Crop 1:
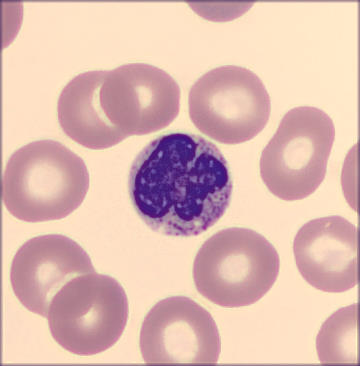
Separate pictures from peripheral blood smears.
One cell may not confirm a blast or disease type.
Neutrophil.
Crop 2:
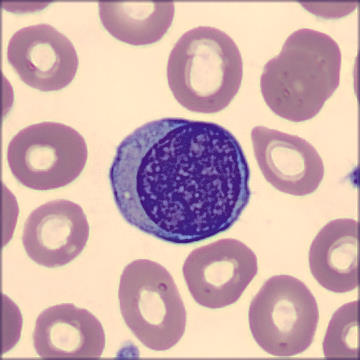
Mantle cell lymphoma cell.
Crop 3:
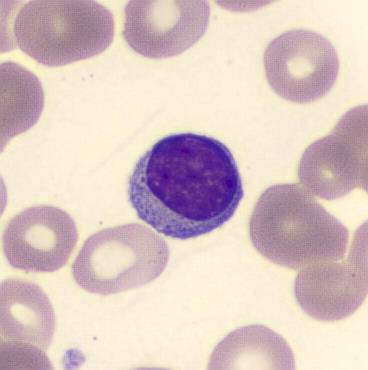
Lymphocyte.
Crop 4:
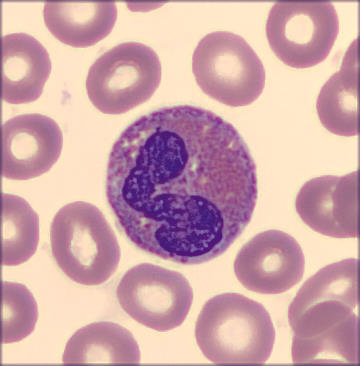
Eosinophil.
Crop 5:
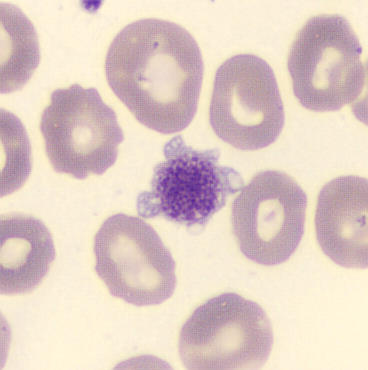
Giant platelet.
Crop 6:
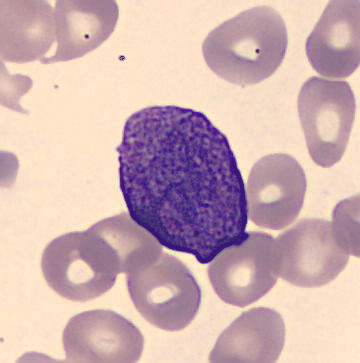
Acute promyelocytic leukemia (AML-M3) cell.